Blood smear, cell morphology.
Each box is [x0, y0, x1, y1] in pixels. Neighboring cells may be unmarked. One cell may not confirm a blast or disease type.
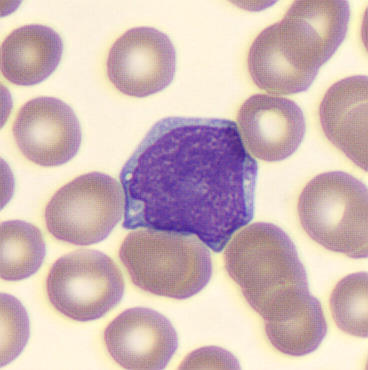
[115, 110, 260, 254]: lymphoblast